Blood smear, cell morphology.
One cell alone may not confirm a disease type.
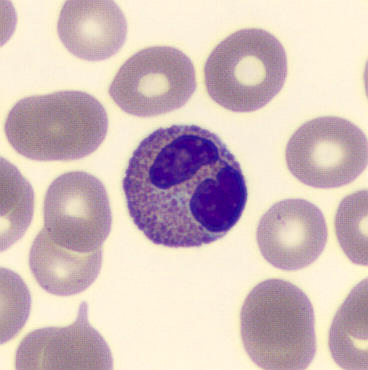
Eosinophil.